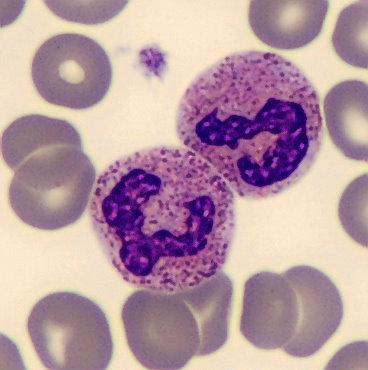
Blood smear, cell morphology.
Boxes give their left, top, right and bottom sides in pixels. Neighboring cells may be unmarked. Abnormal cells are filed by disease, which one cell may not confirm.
Neutrophil: left=87, top=143, right=238, bottom=294
Neutrophil: left=174, top=48, right=325, bottom=201